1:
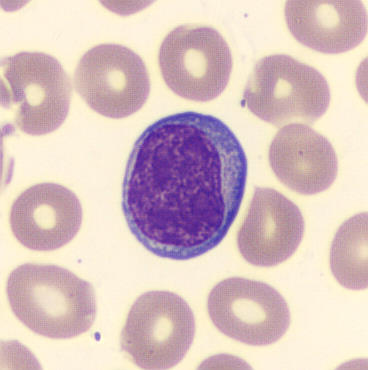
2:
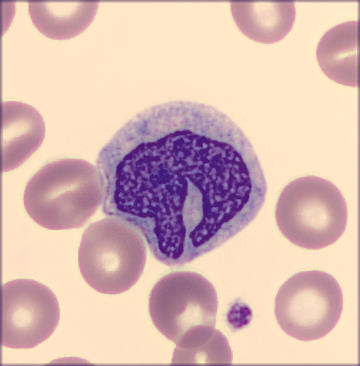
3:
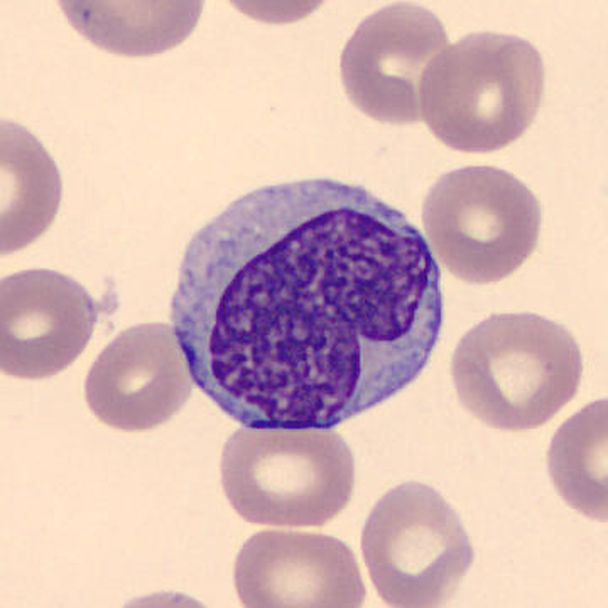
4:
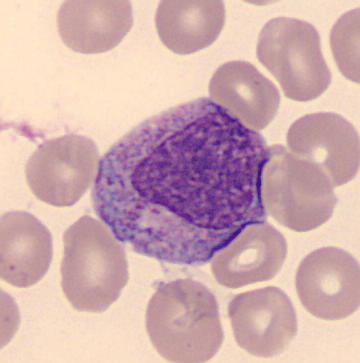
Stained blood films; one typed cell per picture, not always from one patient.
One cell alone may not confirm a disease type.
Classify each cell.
1: hyperbasophilic/activated lymphocyte
2: monocyte
3: monoblast
4: myelocyte